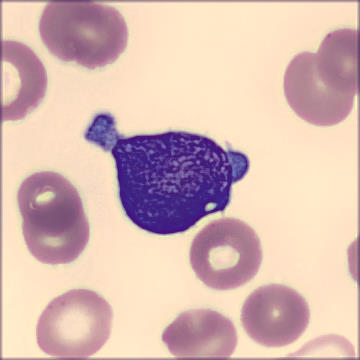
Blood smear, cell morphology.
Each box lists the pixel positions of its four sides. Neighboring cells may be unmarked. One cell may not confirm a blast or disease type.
left=111, top=128, right=246, bottom=235: undifferentiated blast